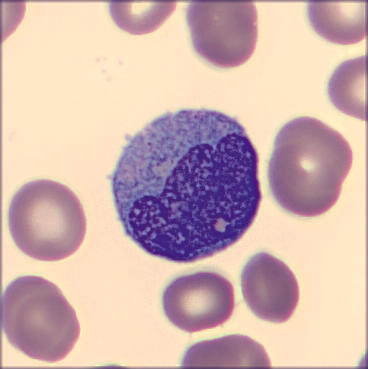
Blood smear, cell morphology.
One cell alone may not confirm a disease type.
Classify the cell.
Monocyte.